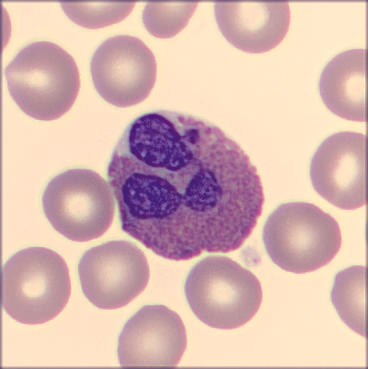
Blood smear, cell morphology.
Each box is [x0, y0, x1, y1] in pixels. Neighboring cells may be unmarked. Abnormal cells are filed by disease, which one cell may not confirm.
Eosinophil: [106, 106, 264, 260]